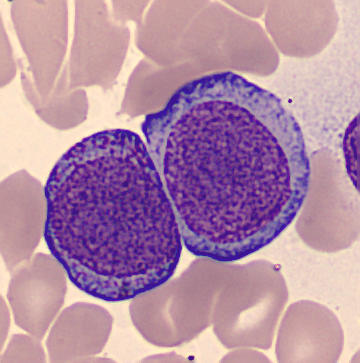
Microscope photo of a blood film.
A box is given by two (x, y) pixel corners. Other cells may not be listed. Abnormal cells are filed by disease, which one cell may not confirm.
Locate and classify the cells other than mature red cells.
Monoblast: (40, 126)-(182, 303)
Monoblast: (143, 70)-(309, 261)